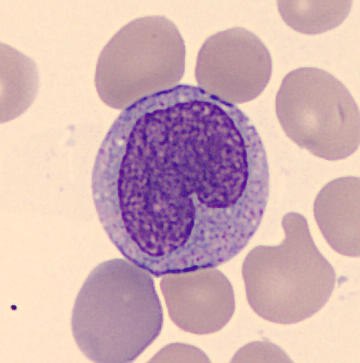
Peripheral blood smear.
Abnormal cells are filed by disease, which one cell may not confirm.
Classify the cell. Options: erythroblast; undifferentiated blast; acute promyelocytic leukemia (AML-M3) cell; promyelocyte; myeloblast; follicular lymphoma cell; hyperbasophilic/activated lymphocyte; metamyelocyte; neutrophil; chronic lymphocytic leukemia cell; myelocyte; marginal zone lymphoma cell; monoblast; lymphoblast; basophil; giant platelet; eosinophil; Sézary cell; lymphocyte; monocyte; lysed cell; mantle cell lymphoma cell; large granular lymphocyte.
Monoblast.